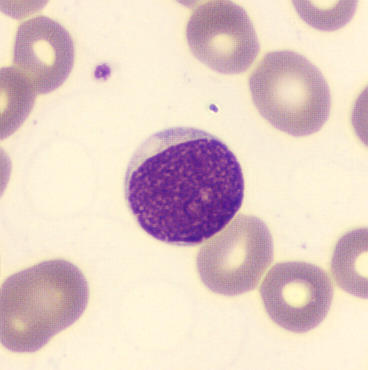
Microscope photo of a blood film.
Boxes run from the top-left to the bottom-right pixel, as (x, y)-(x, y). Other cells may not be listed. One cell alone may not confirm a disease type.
(122, 124)-(247, 247): myeloblast